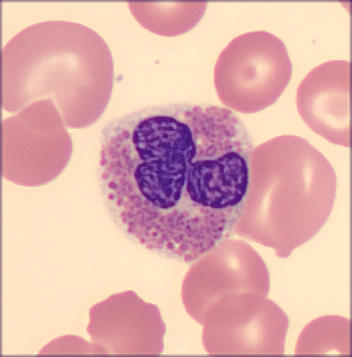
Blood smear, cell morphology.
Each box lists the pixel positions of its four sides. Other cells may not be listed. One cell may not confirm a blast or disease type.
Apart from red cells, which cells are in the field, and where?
Eosinophil: left=93, top=99, right=252, bottom=262